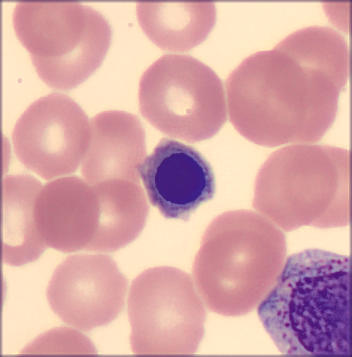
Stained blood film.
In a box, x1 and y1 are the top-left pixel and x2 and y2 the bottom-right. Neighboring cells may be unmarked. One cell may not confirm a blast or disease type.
Erythroblast: x1=141 y1=139 x2=217 y2=219